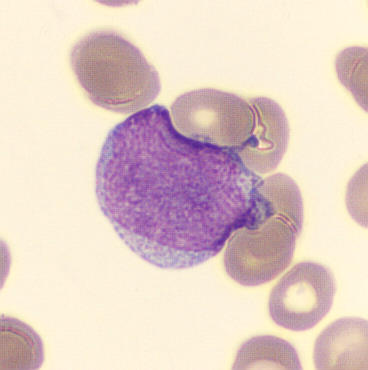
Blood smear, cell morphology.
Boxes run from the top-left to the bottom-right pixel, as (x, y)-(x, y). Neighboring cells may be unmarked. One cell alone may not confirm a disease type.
(92, 102)-(265, 273): acute promyelocytic leukemia (AML-M3) cell